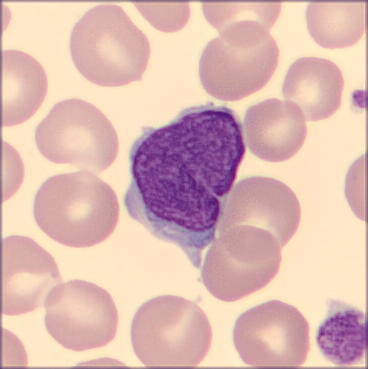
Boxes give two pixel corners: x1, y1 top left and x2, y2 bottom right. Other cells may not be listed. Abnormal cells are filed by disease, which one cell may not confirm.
Peripheral blood smear.
Sézary cell: x1=126 y1=102 x2=244 y2=266